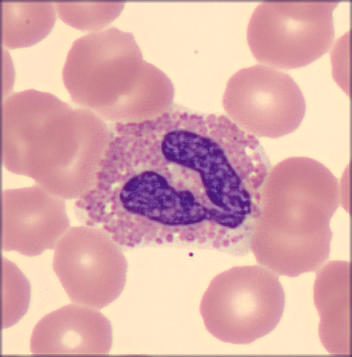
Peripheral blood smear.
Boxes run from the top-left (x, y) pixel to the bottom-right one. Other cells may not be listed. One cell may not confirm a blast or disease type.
Eosinophil: (78, 101) to (267, 254)